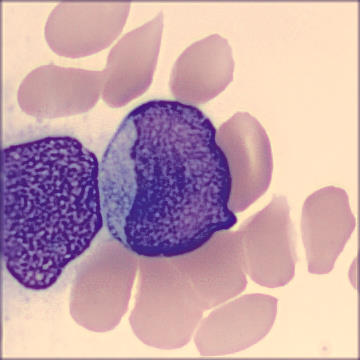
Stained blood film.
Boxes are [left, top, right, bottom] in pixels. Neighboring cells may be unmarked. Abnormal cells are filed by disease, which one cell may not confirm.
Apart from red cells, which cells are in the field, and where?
Lysed cell: [0, 121, 106, 303]
Myeloblast: [98, 100, 238, 258]